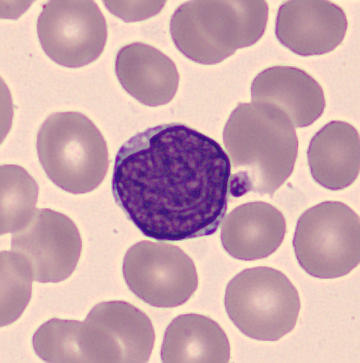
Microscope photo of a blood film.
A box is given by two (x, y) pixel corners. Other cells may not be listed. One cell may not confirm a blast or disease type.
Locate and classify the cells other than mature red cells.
Sézary cell: (110, 120)-(231, 241)